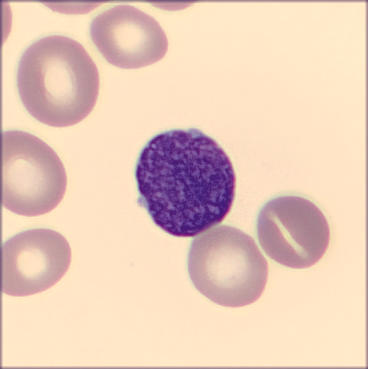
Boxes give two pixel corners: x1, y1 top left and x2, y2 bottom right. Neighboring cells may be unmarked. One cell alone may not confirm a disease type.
Stained blood film.
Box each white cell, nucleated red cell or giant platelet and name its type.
Lymphoblast: x1=133 y1=125 x2=235 y2=238